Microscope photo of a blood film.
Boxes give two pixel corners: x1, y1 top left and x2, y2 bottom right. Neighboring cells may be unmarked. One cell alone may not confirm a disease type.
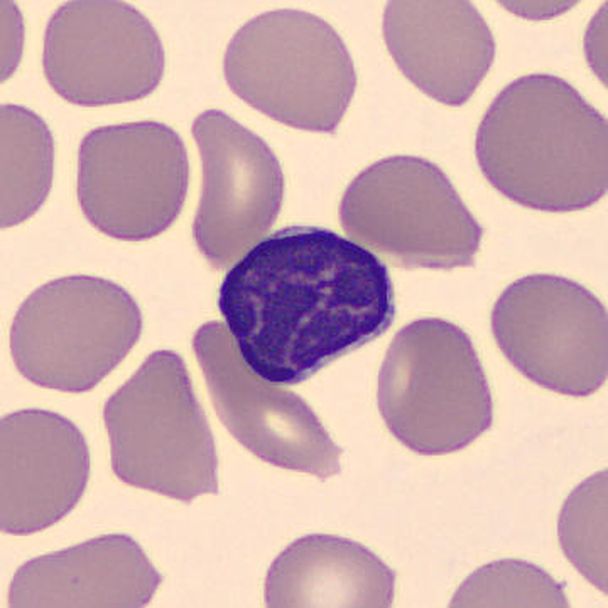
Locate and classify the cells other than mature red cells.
Chronic lymphocytic leukemia cell: x1=214 y1=223 x2=397 y2=385